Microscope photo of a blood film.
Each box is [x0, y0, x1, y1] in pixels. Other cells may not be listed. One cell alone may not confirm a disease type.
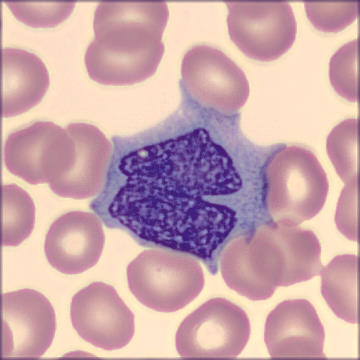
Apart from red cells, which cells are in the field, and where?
Monocyte: [89, 100, 271, 269]